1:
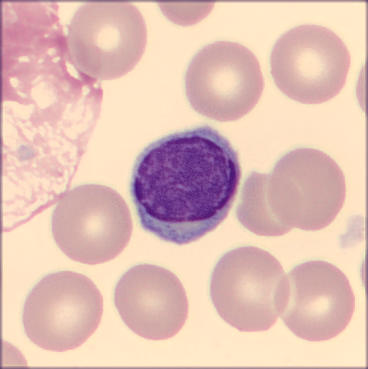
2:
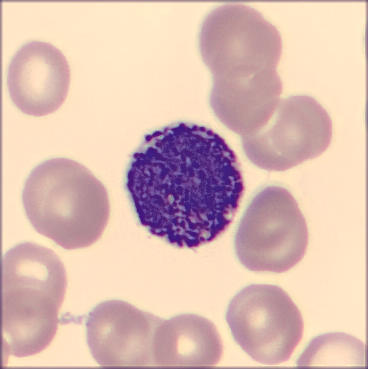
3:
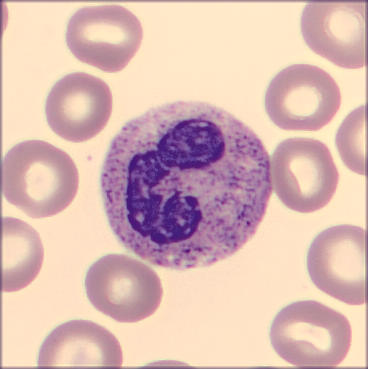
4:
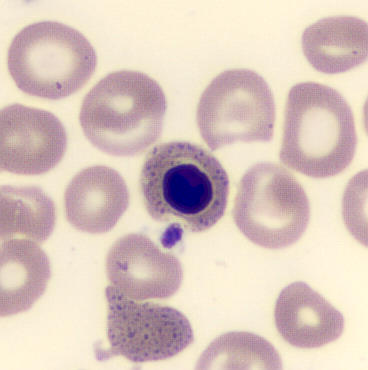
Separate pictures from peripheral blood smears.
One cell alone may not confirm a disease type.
1: lymphocyte
2: basophil
3: neutrophil
4: erythroblast